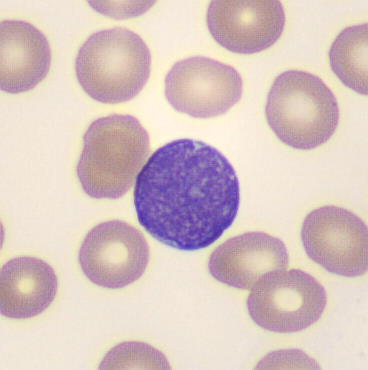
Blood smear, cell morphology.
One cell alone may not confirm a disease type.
The cell is an undifferentiated blast.